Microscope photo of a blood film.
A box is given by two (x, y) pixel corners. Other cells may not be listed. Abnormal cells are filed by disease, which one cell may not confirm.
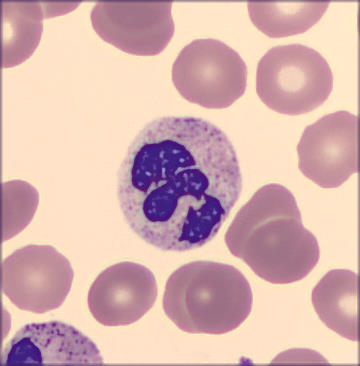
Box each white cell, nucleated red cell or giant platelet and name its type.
Neutrophil: (114, 116)-(243, 254)